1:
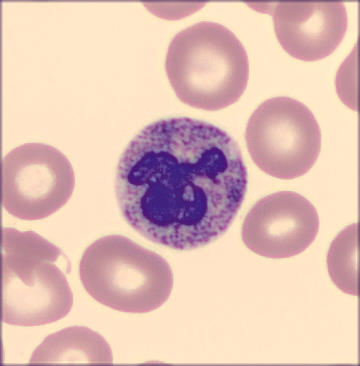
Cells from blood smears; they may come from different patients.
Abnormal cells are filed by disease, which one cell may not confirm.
Neutrophil.
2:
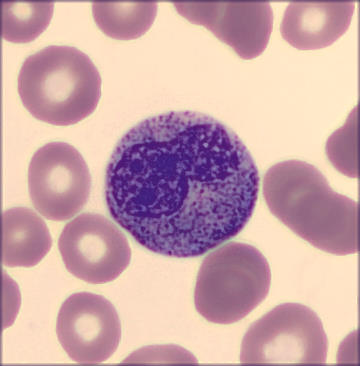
Metamyelocyte.
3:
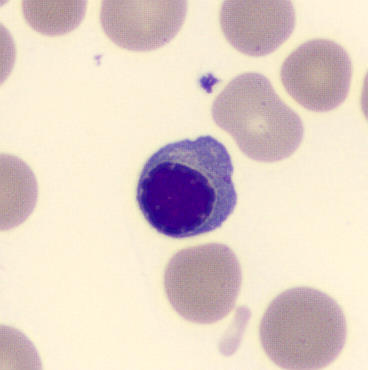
Erythroblast.
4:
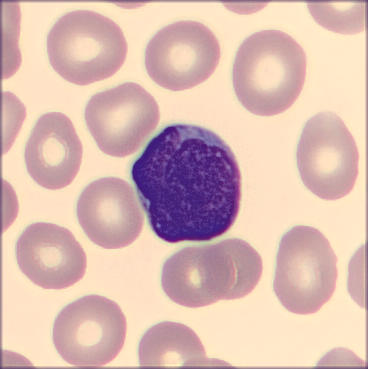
Lymphoblast.
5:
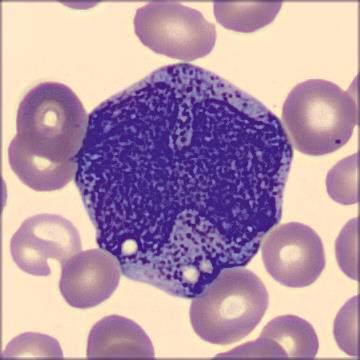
Acute promyelocytic leukemia (AML-M3) cell.
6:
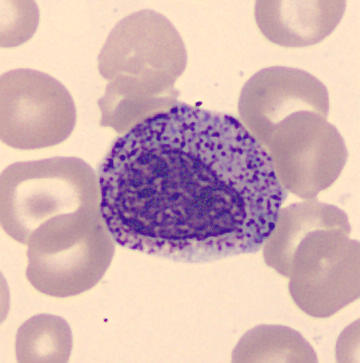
Promyelocyte.